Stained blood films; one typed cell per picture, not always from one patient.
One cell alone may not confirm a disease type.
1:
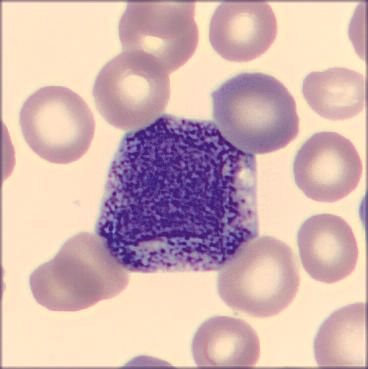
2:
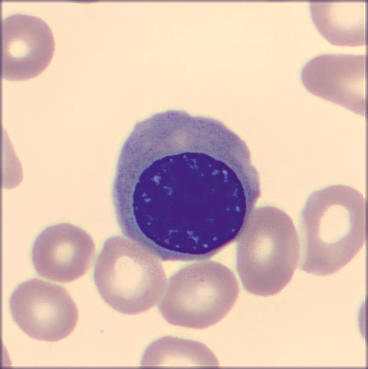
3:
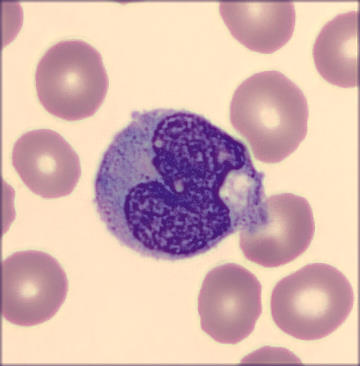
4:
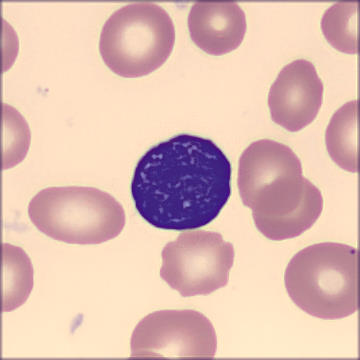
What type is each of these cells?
1: promyelocyte
2: erythroblast
3: monocyte
4: undifferentiated blast